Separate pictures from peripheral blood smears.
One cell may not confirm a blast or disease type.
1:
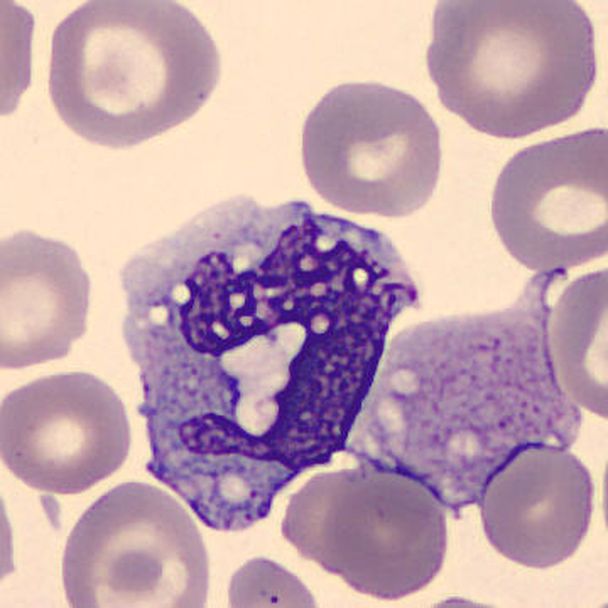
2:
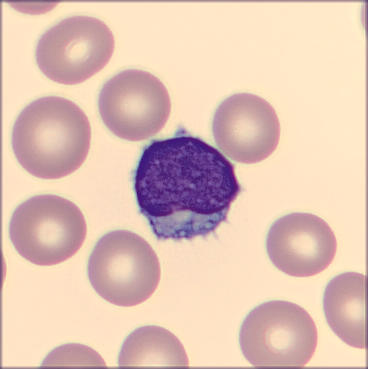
1: monocyte
2: lymphocyte